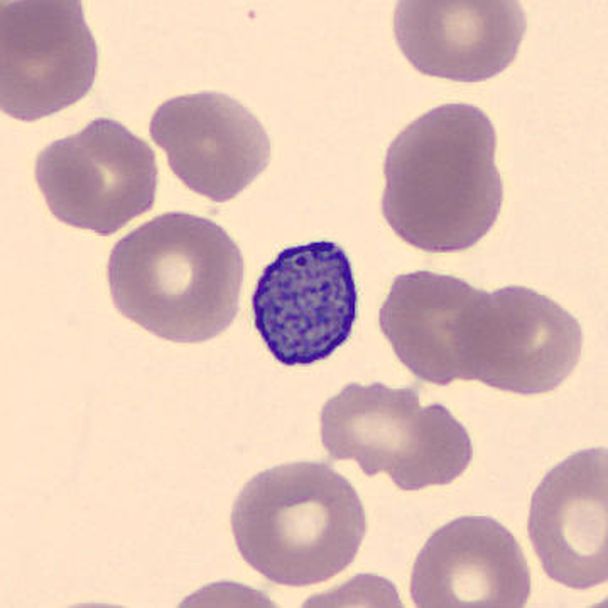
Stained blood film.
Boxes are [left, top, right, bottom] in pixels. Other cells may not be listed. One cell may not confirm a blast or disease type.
[251, 234, 361, 365]: giant platelet